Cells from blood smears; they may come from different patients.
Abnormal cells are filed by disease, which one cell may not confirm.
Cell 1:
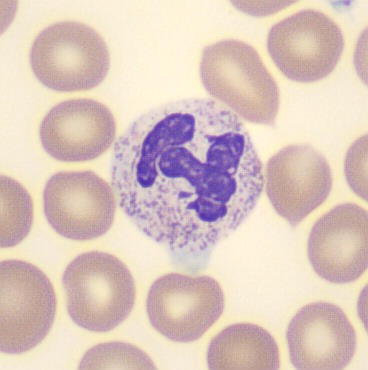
Neutrophil.
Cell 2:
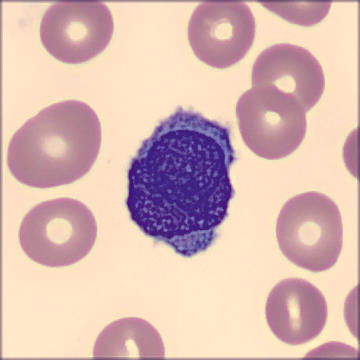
Acute promyelocytic leukemia (AML-M3) cell.
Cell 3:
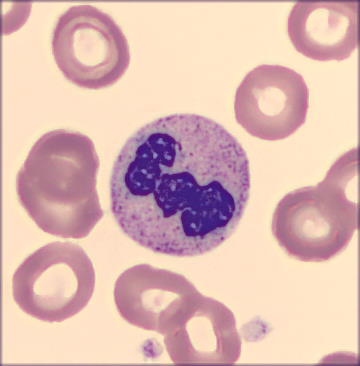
Neutrophil.
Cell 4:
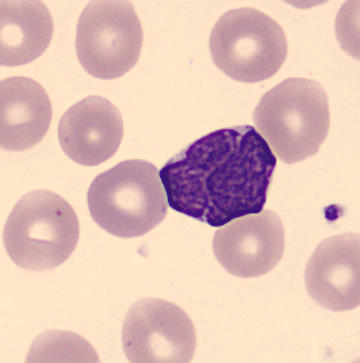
Follicular lymphoma cell.